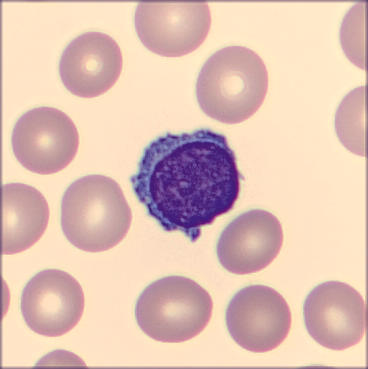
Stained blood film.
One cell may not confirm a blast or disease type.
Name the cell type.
The cell is a lymphocyte.